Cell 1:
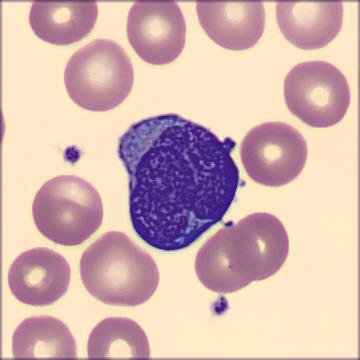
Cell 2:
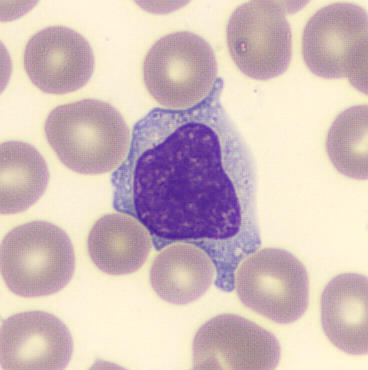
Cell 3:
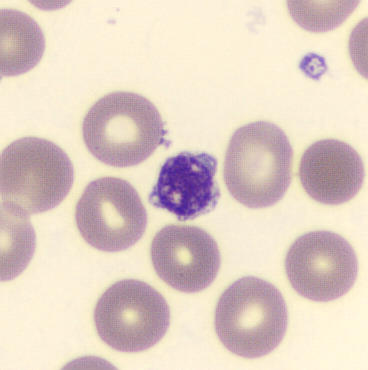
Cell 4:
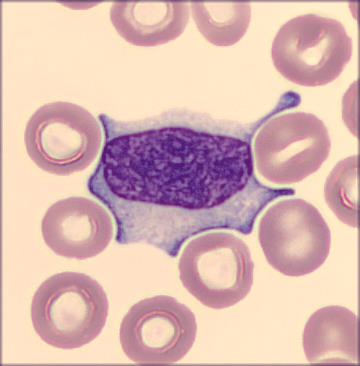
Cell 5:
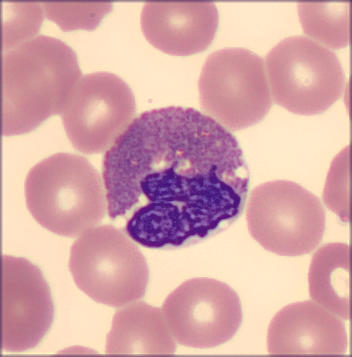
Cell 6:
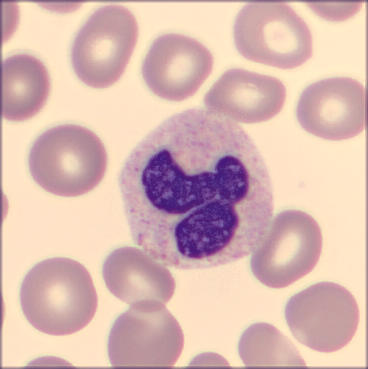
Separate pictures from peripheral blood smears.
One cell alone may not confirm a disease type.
Cell 1: acute promyelocytic leukemia (AML-M3) cell
Cell 2: hyperbasophilic/activated lymphocyte
Cell 3: giant platelet
Cell 4: hyperbasophilic/activated lymphocyte
Cell 5: eosinophil
Cell 6: neutrophil